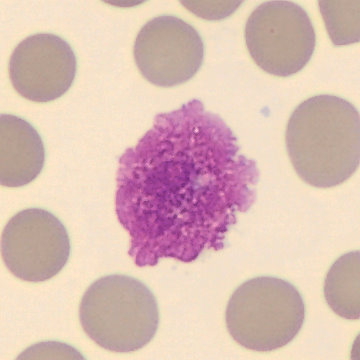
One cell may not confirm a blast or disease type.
Microscope photo of a blood film.
Lysed cell.